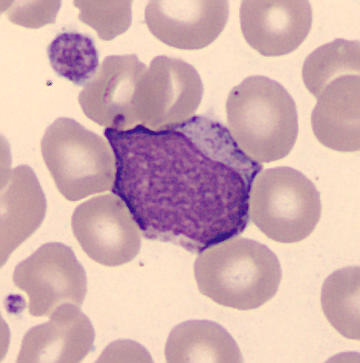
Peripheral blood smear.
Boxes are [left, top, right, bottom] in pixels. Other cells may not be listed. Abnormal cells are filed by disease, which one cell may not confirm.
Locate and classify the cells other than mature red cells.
Myelocyte: [104, 113, 260, 254]